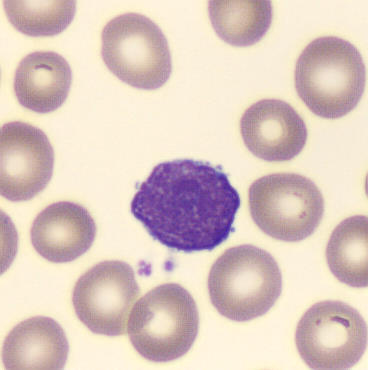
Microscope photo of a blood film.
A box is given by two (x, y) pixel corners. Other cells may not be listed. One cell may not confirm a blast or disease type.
Lymphoblast: (129, 155)-(242, 254)